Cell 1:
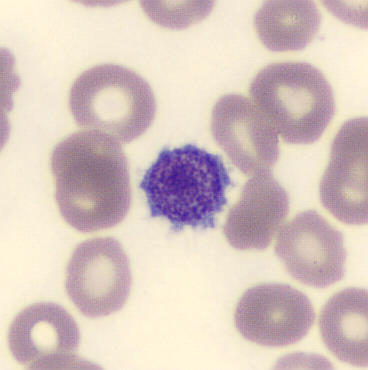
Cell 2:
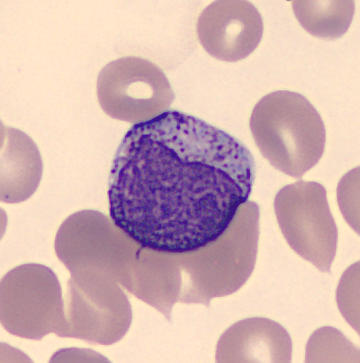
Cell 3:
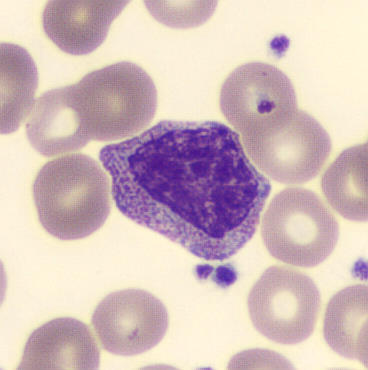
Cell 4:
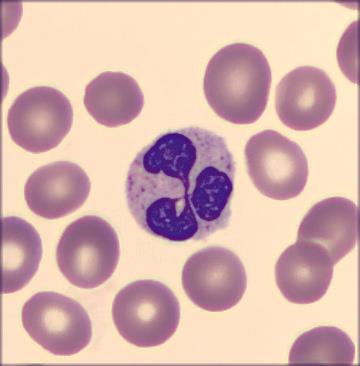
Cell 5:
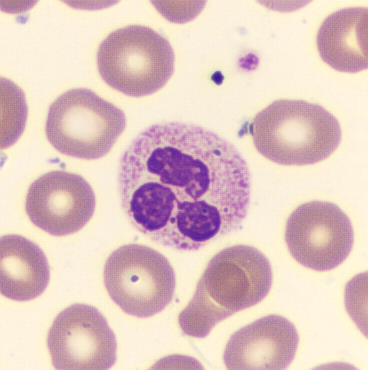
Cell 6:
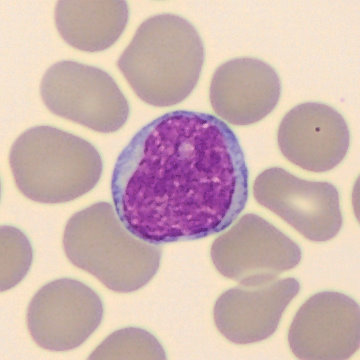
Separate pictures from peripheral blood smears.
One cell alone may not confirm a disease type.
Cell 1: giant platelet
Cell 2: myelocyte
Cell 3: myelocyte
Cell 4: neutrophil
Cell 5: neutrophil
Cell 6: chronic lymphocytic leukemia cell